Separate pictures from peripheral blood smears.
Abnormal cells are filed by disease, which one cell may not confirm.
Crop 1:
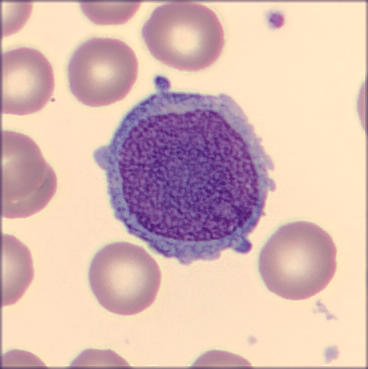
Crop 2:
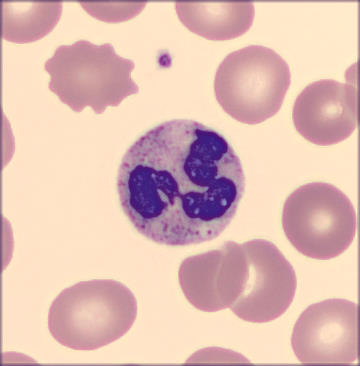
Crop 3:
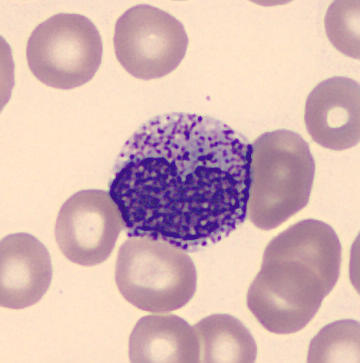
Crop 1: monoblast
Crop 2: neutrophil
Crop 3: metamyelocyte